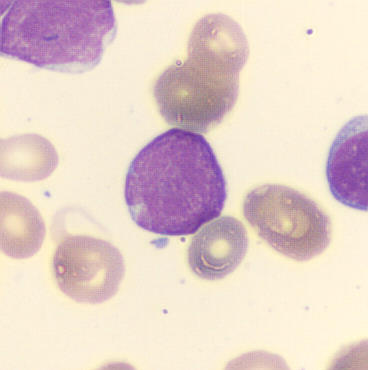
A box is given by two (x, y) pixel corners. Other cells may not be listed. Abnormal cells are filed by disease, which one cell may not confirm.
Peripheral blood smear.
Lymphoblast: (0, 0)-(133, 77)
Lymphoblast: (120, 123)-(230, 236)